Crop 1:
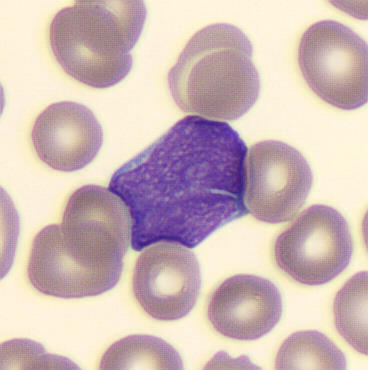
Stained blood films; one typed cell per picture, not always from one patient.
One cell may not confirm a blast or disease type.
Myeloblast.
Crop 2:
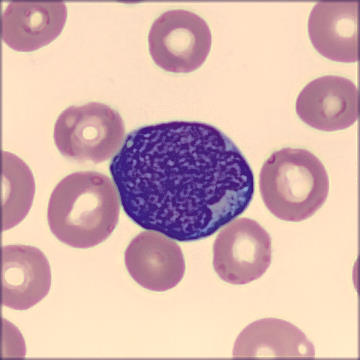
Lymphoblast.
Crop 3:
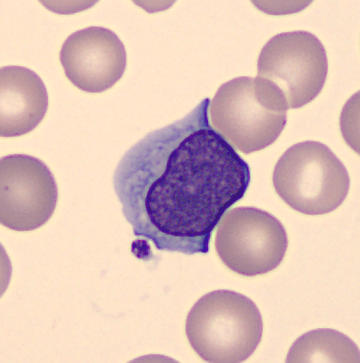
Hyperbasophilic/activated lymphocyte.
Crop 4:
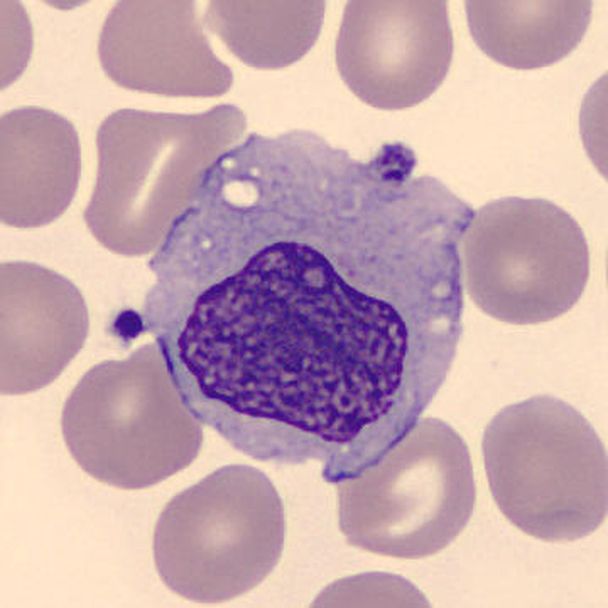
Monocyte.